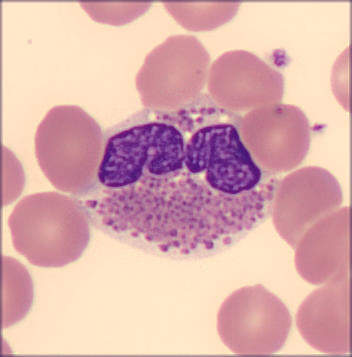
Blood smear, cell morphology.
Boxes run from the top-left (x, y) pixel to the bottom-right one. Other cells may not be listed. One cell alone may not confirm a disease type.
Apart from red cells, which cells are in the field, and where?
Eosinophil: (86, 96) to (270, 264)